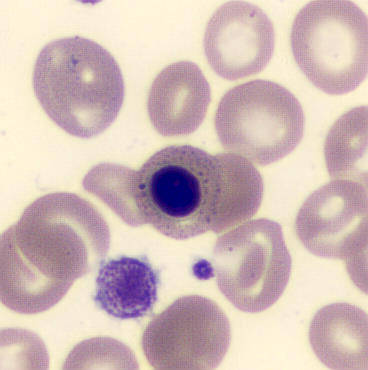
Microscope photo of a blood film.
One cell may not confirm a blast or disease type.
The cell is an erythroblast.